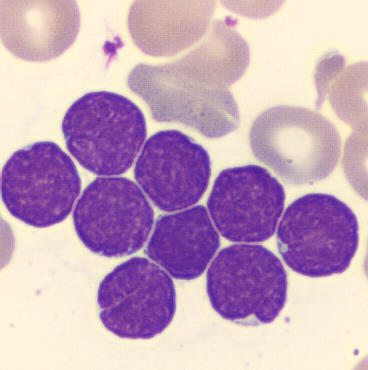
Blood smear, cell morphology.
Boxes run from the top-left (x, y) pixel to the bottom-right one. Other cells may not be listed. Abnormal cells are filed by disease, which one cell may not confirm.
(1, 138) to (81, 226): follicular lymphoma cell
(52, 56) to (129, 182): follicular lymphoma cell
(132, 80) to (197, 211): follicular lymphoma cell
(146, 204) to (220, 278): follicular lymphoma cell
(202, 126) to (279, 242): follicular lymphoma cell
(203, 242) to (291, 328): follicular lymphoma cell
(277, 165) to (359, 279): follicular lymphoma cell
7 cells are marked: follicular lymphoma cell (7).